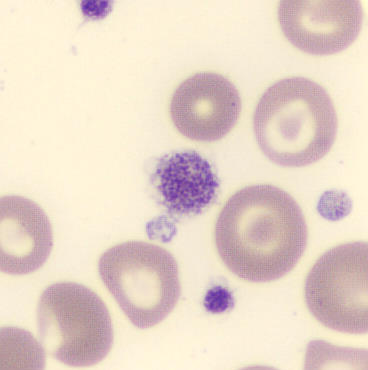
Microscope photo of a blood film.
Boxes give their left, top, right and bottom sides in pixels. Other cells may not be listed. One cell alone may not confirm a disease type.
Giant platelet: left=137, top=142, right=241, bottom=219